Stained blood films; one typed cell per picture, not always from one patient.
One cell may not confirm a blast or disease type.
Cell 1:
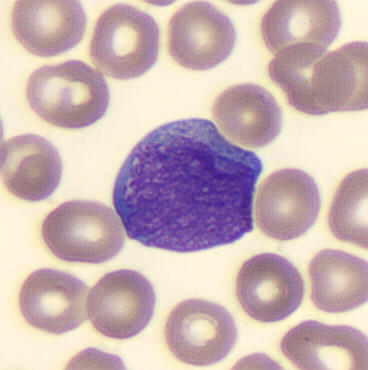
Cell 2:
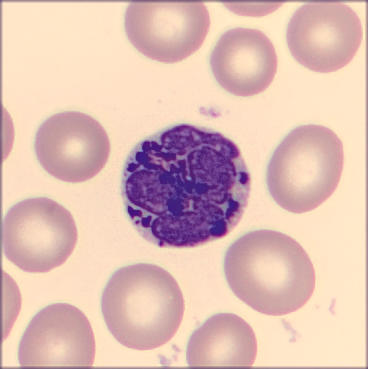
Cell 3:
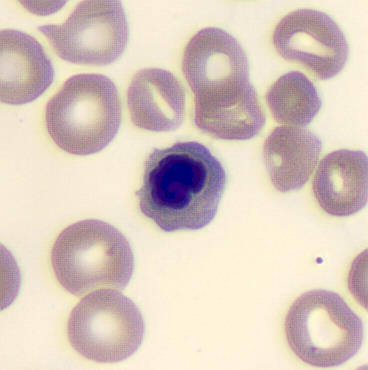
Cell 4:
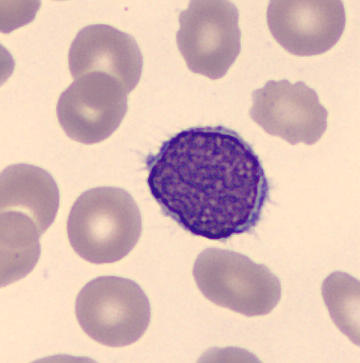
Cell 1: myeloblast
Cell 2: basophil
Cell 3: erythroblast
Cell 4: lymphocyte